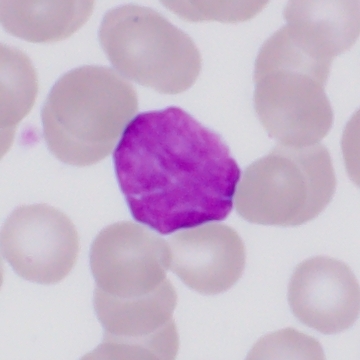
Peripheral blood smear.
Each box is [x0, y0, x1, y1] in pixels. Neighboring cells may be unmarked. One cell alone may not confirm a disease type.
[111, 104, 240, 234]: follicular lymphoma cell